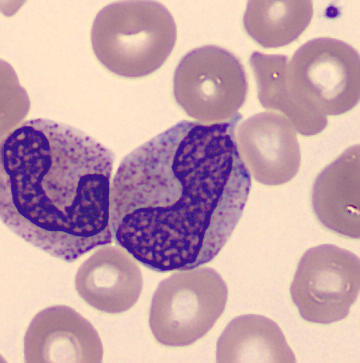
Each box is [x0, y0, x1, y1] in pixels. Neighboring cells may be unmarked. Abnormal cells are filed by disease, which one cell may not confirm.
Microscope photo of a blood film.
[0, 115, 115, 264]: metamyelocyte
[109, 117, 253, 274]: metamyelocyte